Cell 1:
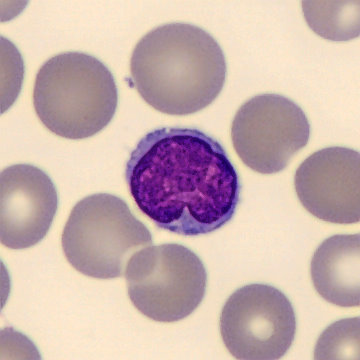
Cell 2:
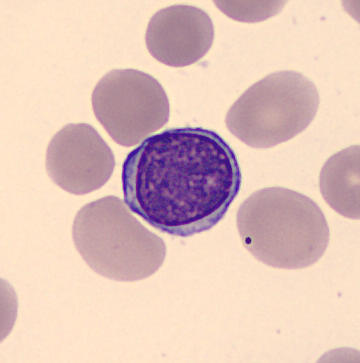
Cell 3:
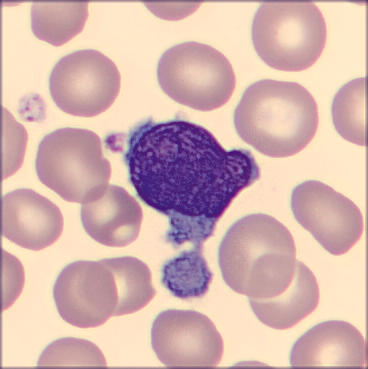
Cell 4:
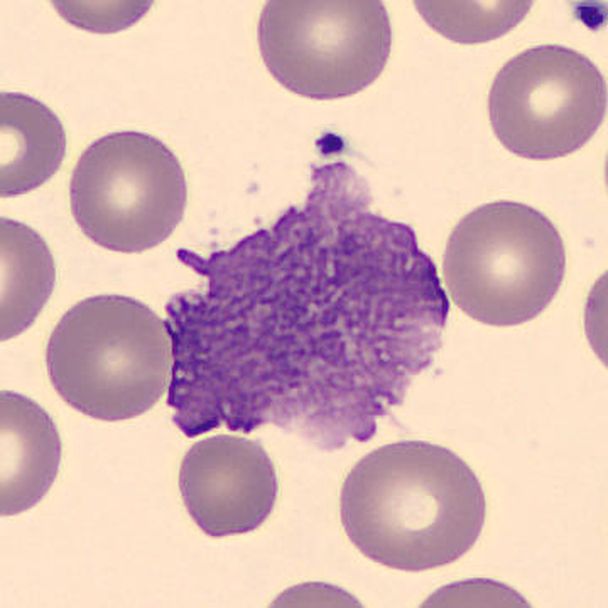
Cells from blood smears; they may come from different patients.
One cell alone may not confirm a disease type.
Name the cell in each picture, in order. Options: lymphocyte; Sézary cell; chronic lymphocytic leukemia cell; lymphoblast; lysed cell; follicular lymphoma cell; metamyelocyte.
Cell 1: lymphocyte
Cell 2: chronic lymphocytic leukemia cell
Cell 3: Sézary cell
Cell 4: lysed cell